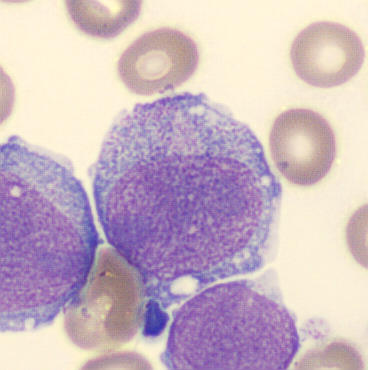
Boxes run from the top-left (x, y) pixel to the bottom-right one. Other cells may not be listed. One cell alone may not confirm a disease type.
Stained blood film.
3 cells are marked: monoblast (3).
Monoblast: (0, 140) to (97, 328)
Monoblast: (95, 42) to (288, 284)
Monoblast: (147, 297) to (290, 370)